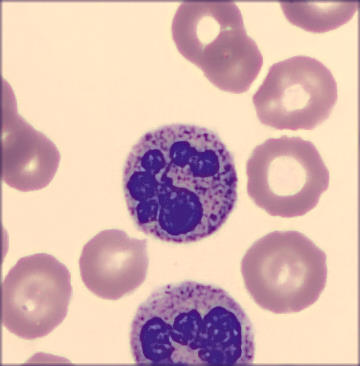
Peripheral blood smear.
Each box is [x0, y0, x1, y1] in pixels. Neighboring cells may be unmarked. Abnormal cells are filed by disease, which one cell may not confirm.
Neutrophil: [123, 121, 238, 247]